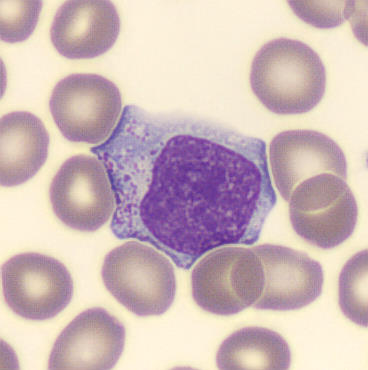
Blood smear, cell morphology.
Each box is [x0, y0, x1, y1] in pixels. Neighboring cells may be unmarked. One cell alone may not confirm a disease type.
[91, 103, 281, 271]: large granular lymphocyte